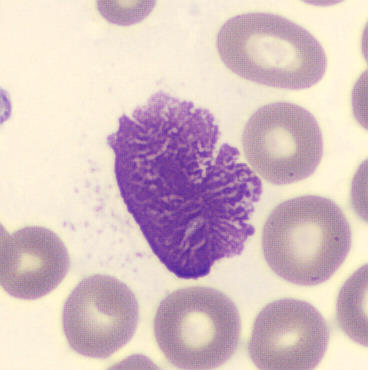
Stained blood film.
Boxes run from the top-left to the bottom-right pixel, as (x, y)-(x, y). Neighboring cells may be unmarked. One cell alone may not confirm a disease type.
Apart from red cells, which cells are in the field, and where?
Lysed cell: (107, 91)-(263, 280)